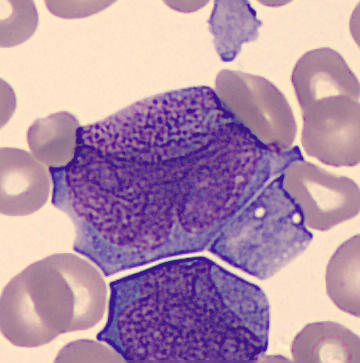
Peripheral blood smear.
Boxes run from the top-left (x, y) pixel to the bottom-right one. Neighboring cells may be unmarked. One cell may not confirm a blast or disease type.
(42, 81) to (281, 270): acute promyelocytic leukemia (AML-M3) cell
(96, 265) to (281, 343): follicular lymphoma cell